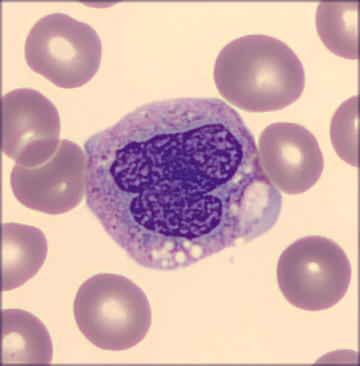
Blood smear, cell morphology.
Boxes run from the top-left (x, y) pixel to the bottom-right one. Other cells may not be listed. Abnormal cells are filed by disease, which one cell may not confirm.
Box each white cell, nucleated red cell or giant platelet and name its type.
Monocyte: (80, 94) to (281, 273)